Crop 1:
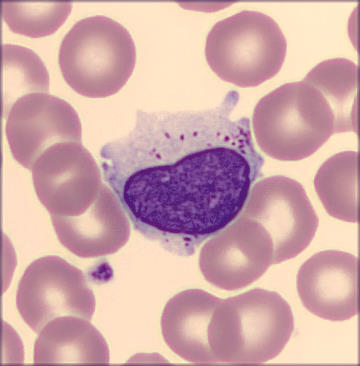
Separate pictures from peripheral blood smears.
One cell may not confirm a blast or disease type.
Large granular lymphocyte.
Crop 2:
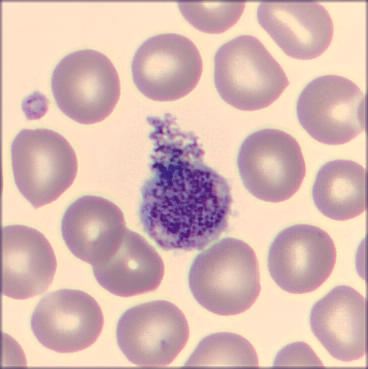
Giant platelet.